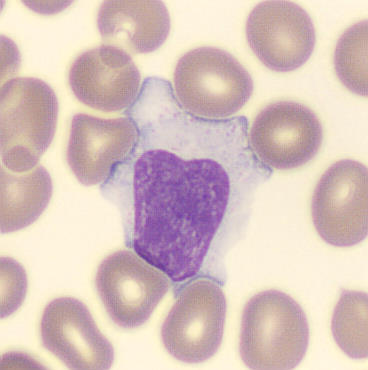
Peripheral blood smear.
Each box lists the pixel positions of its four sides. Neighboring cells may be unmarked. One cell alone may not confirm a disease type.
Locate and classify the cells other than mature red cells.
Large granular lymphocyte: left=127, top=100, right=267, bottom=292